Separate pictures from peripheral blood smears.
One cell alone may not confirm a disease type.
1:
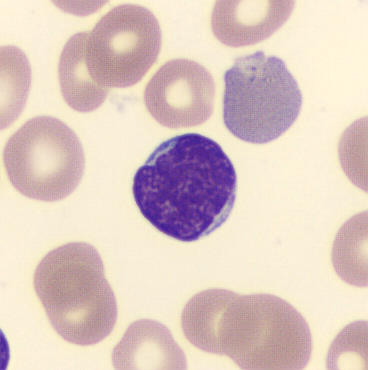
Mantle cell lymphoma cell.
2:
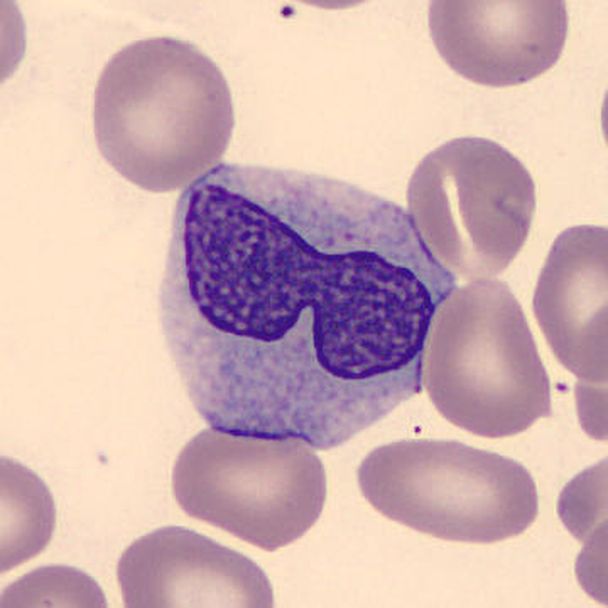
Monocyte.